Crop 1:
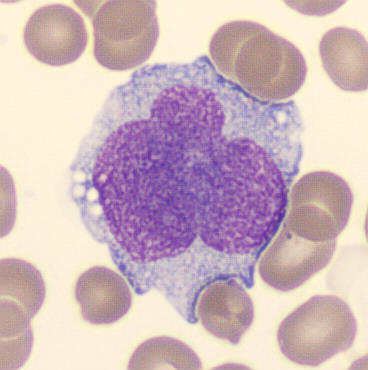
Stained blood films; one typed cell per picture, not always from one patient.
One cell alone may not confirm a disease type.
Monoblast.
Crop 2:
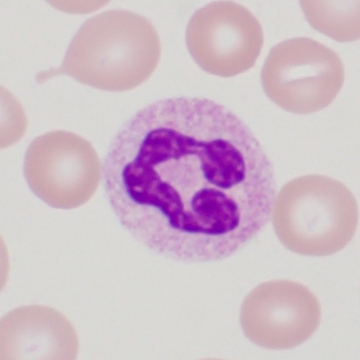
Neutrophil.
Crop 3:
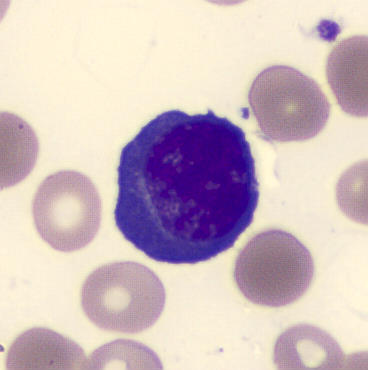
Hyperbasophilic/activated lymphocyte.